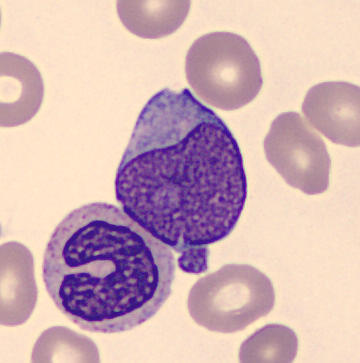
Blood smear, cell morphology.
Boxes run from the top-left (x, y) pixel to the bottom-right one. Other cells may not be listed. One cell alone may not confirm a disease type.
Myeloblast: (114, 85) to (249, 256)